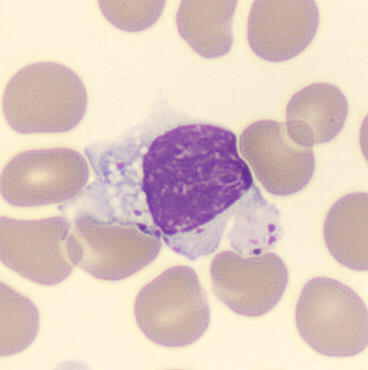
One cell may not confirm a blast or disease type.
Microscope photo of a blood film.
Classified as a large granular lymphocyte.